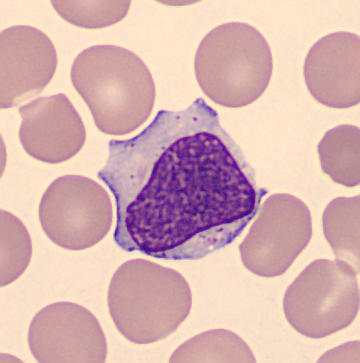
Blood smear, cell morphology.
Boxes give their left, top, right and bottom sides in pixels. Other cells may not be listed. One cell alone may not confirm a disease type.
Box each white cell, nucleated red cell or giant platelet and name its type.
Large granular lymphocyte: left=99, top=98, right=257, bottom=263